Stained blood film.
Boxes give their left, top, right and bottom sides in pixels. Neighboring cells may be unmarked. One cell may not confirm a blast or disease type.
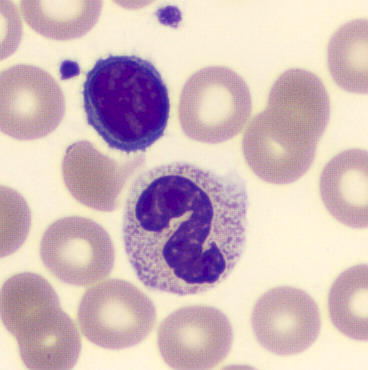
left=80, top=52, right=172, bottom=152: lymphocyte
left=121, top=159, right=249, bottom=298: neutrophil